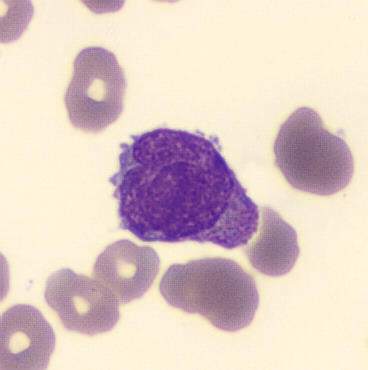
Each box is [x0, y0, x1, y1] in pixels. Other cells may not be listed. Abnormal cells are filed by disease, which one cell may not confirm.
Stained blood film.
Acute promyelocytic leukemia (AML-M3) cell: [108, 124, 258, 250]